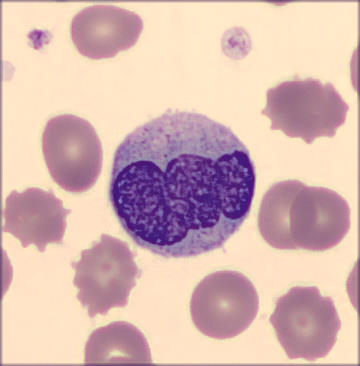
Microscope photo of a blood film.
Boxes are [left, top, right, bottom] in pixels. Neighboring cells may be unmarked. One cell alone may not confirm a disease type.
Monocyte: [106, 109, 258, 261]